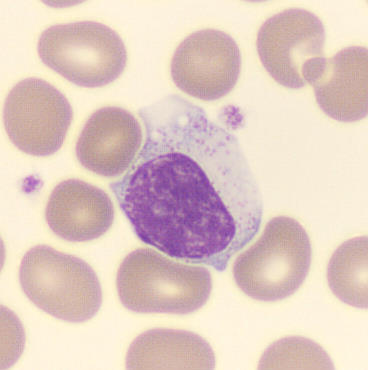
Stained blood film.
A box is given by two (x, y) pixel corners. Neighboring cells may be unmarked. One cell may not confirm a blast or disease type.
(114, 99)-(263, 274): large granular lymphocyte